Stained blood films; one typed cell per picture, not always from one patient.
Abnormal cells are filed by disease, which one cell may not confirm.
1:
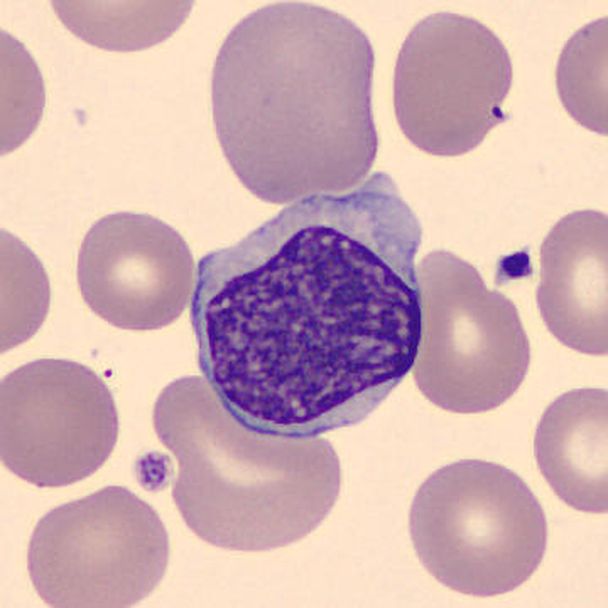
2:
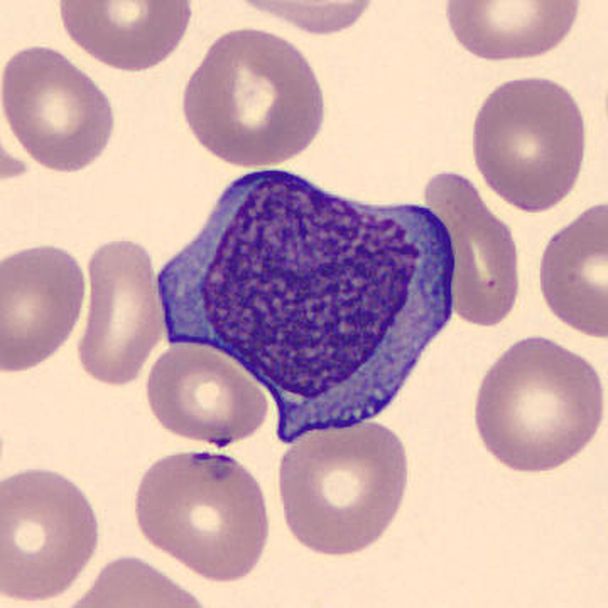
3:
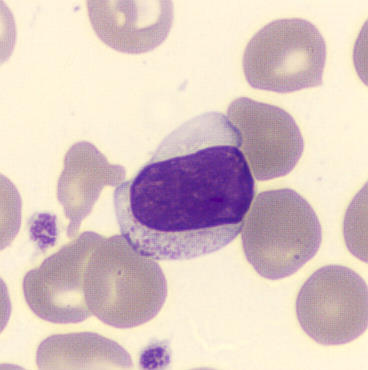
1: lymphocyte
2: monoblast
3: large granular lymphocyte